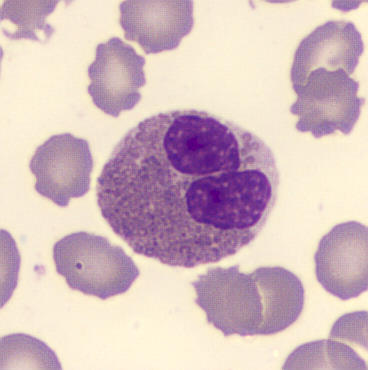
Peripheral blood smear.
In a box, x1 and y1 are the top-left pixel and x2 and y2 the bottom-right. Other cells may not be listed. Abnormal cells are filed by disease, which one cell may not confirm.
Eosinophil: x1=93 y1=105 x2=281 y2=271